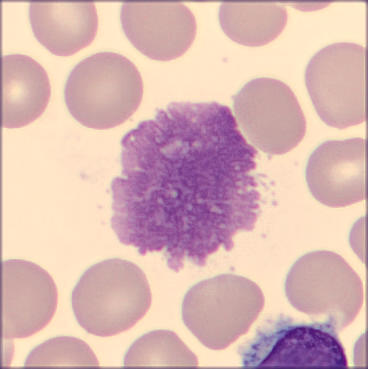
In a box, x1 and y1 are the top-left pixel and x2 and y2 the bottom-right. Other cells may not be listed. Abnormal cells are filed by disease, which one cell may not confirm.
Blood smear, cell morphology.
Lysed cell: x1=110 y1=100 x2=259 y2=270